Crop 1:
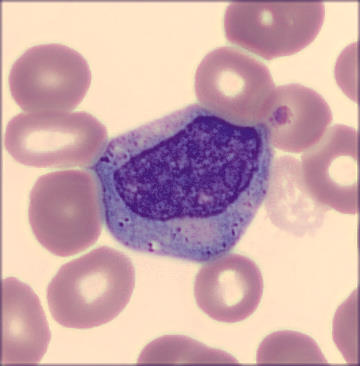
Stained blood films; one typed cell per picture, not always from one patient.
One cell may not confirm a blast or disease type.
Myelocyte.
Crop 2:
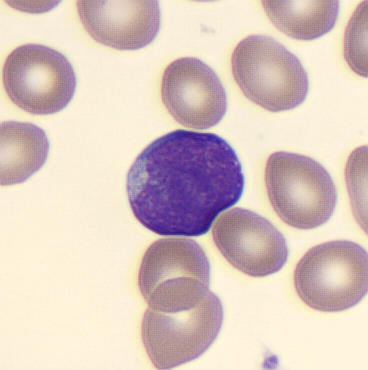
Lymphoblast.
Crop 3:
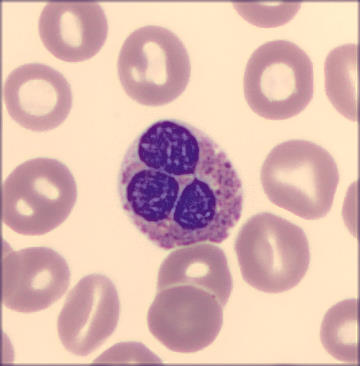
Eosinophil.
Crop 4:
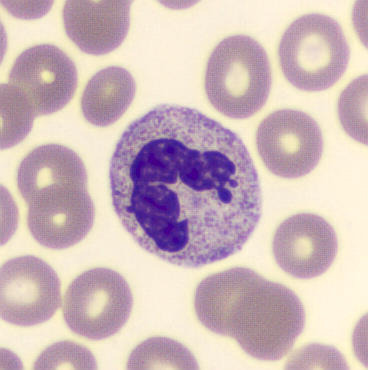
Neutrophil.